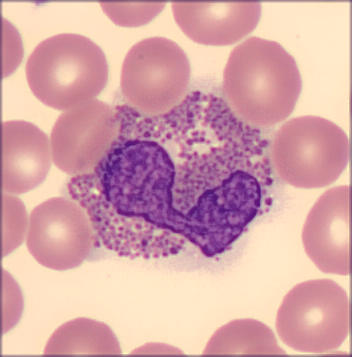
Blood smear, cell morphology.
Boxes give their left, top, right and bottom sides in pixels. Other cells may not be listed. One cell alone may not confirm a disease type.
Eosinophil: left=71, top=82, right=277, bottom=280